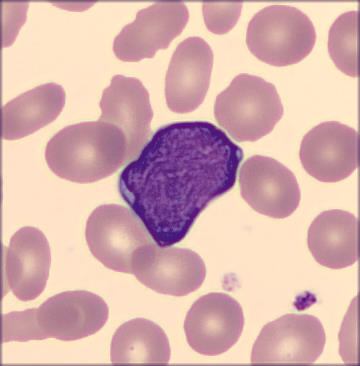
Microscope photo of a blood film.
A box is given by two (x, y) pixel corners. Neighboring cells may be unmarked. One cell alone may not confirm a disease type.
(117, 120)-(243, 246): lymphoblast